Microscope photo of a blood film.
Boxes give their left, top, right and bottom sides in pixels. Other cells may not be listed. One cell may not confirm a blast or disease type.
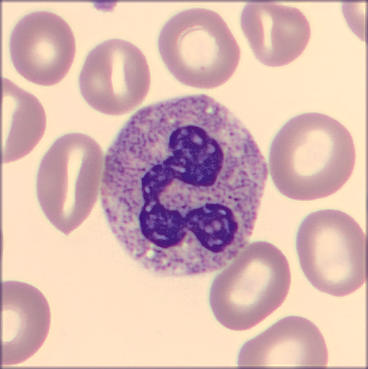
Neutrophil: left=97, top=93, right=268, bottom=279